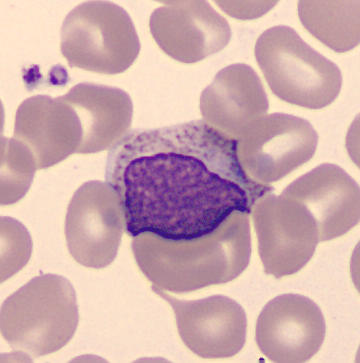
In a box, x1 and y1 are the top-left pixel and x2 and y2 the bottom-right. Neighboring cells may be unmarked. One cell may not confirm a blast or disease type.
Stained blood film.
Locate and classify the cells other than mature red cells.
Myelocyte: x1=105 y1=119 x2=260 y2=248